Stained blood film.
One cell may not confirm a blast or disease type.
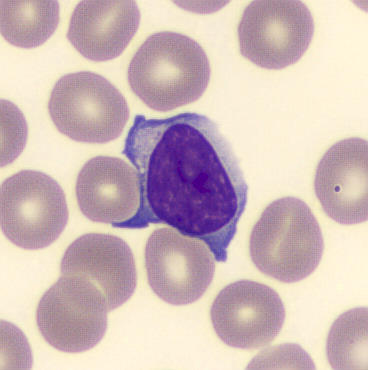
The cell is a hyperbasophilic/activated lymphocyte.